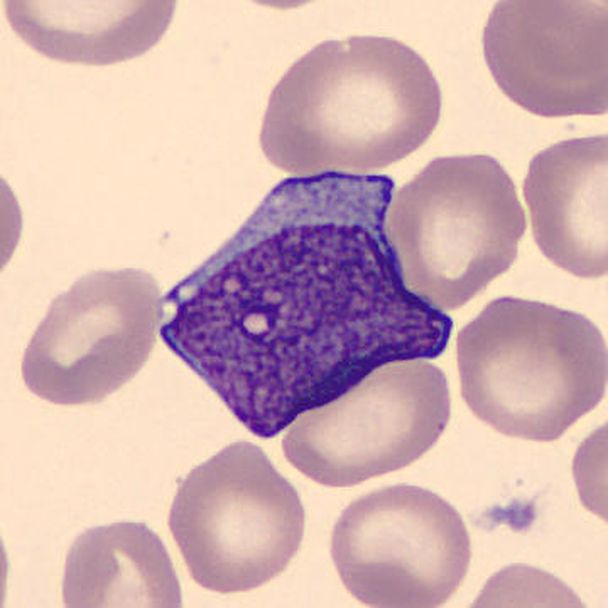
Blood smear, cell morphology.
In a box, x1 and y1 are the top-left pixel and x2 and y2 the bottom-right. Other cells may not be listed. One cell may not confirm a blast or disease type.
Myeloblast: x1=159 y1=172 x2=440 y2=446